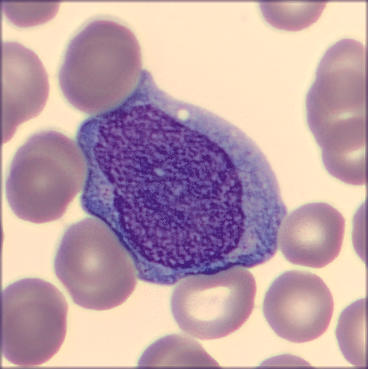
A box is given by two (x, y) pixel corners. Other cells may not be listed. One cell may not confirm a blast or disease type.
Stained blood film.
(74, 76)-(285, 287): monoblast